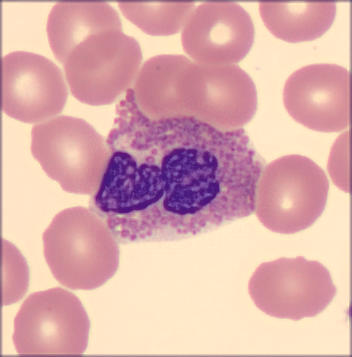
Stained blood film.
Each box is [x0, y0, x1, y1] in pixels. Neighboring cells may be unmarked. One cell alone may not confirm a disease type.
[92, 103, 264, 245]: eosinophil